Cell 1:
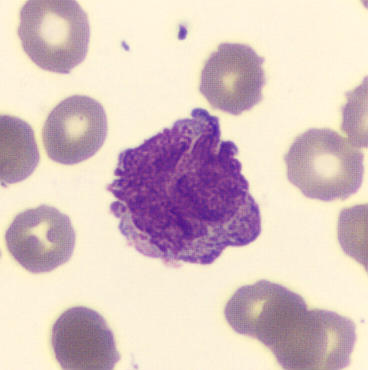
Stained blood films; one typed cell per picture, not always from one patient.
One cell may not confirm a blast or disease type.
Acute promyelocytic leukemia (AML-M3) cell.
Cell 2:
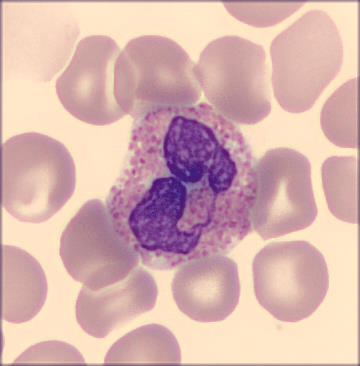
Eosinophil.